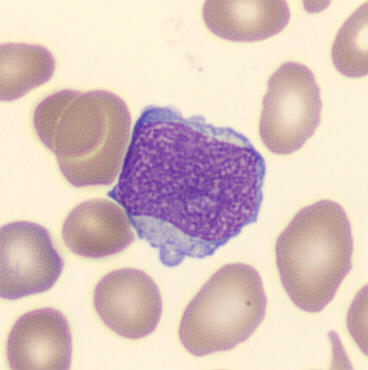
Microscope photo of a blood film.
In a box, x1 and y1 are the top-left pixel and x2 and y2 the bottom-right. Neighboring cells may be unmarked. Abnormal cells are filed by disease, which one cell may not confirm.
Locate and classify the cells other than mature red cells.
Myeloblast: x1=108 y1=103 x2=270 y2=267